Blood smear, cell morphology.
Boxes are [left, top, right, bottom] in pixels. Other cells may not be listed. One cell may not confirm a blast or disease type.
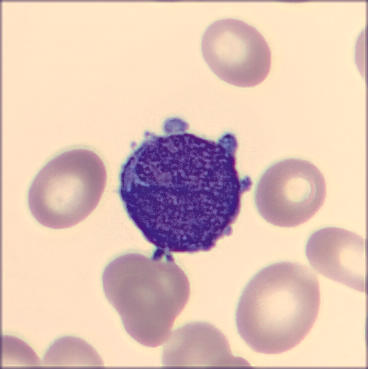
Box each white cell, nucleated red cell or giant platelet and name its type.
Acute promyelocytic leukemia (AML-M3) cell: [115, 116, 242, 254]